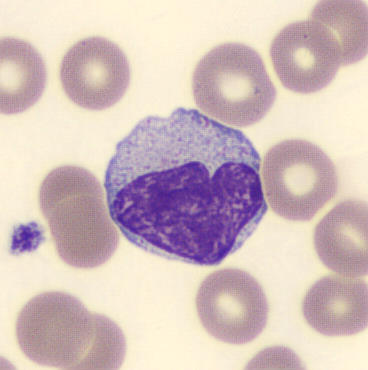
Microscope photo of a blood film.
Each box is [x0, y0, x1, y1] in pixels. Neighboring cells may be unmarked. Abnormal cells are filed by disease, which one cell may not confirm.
[102, 106, 270, 268]: monocyte